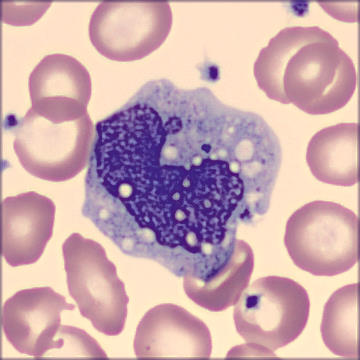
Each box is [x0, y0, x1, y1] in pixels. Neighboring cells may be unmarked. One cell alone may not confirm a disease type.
Stained blood film.
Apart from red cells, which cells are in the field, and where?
Monocyte: [82, 78, 279, 300]